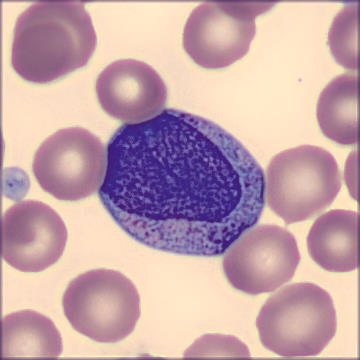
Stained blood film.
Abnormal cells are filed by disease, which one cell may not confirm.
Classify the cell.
Acute promyelocytic leukemia (AML-M3) cell.